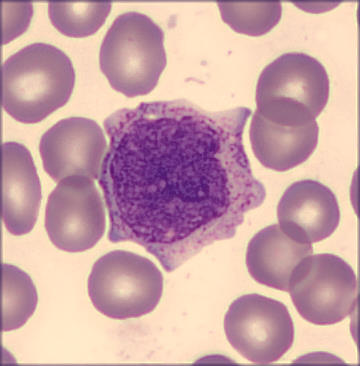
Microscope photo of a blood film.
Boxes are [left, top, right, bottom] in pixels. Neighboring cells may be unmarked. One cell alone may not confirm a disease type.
Acute promyelocytic leukemia (AML-M3) cell: [96, 98, 261, 270]